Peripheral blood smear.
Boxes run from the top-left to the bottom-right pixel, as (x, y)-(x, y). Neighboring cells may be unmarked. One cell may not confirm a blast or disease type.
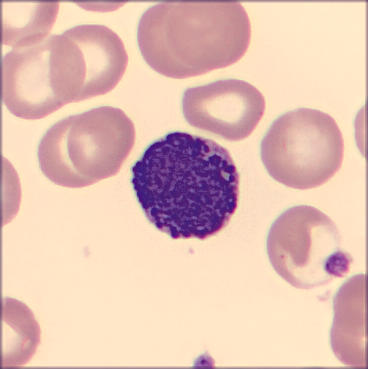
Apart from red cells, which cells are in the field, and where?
Basophil: (129, 129)-(240, 241)